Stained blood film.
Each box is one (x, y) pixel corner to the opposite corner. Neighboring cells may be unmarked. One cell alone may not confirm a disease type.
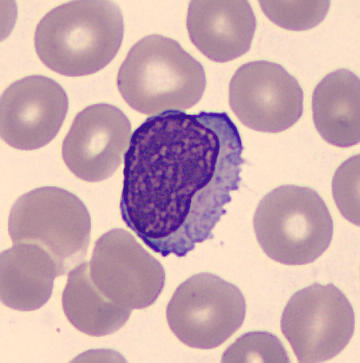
(118, 106) to (245, 258): hyperbasophilic/activated lymphocyte